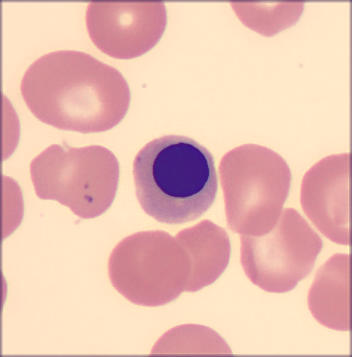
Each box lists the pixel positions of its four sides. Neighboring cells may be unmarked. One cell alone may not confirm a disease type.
Blood smear, cell morphology.
left=132, top=132, right=218, bottom=224: erythroblast